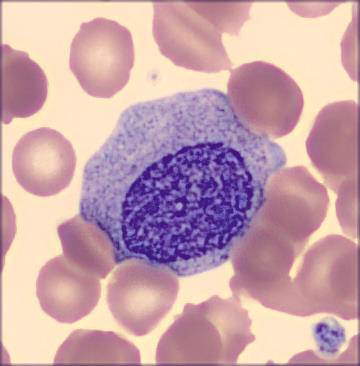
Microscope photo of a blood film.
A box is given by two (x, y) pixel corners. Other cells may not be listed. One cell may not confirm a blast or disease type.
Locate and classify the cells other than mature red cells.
Myelocyte: (77, 87)-(283, 279)